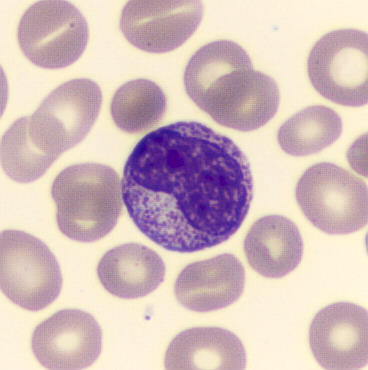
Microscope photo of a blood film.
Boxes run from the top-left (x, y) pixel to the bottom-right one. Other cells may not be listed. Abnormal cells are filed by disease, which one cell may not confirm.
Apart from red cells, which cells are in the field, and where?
Metamyelocyte: (118, 117) to (258, 257)